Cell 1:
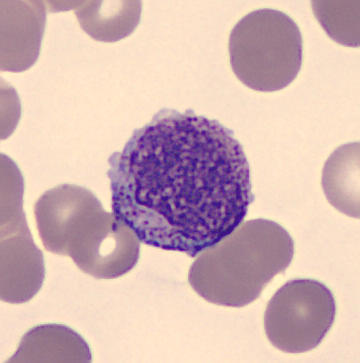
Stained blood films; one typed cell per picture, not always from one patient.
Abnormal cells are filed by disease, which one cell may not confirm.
Myelocyte.
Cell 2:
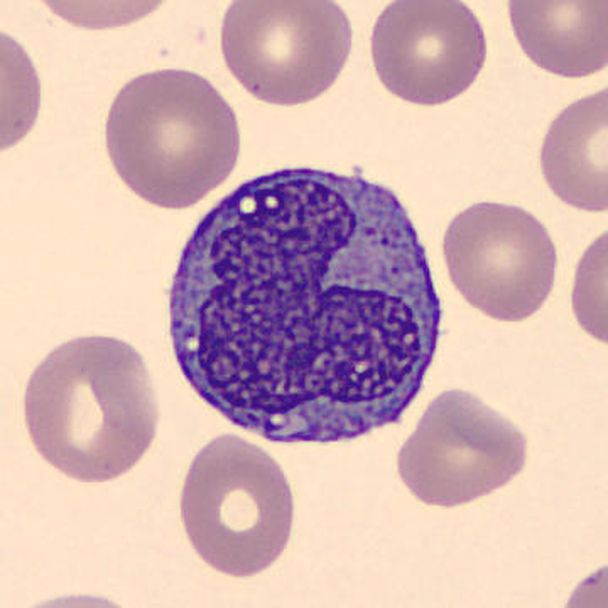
Monocyte.